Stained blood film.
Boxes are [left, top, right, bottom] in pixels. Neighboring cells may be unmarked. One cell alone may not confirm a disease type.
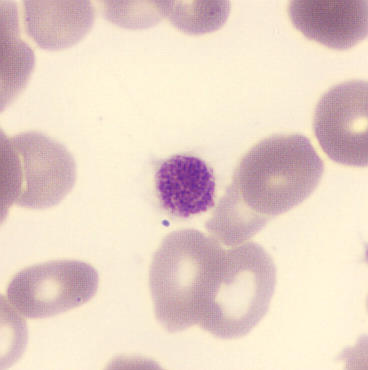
[151, 154, 221, 219]: giant platelet